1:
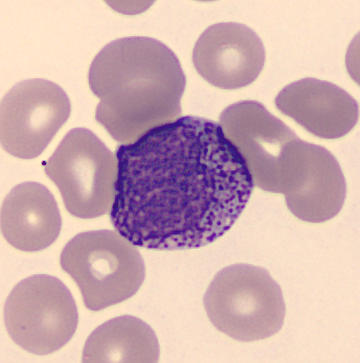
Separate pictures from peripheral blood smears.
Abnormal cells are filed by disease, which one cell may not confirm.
Myelocyte.
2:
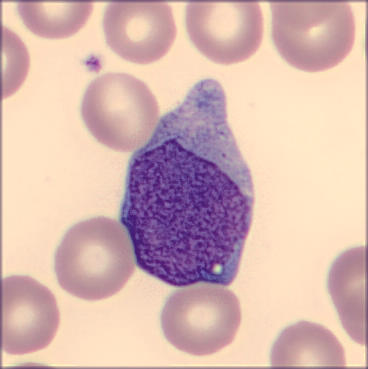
Monoblast.
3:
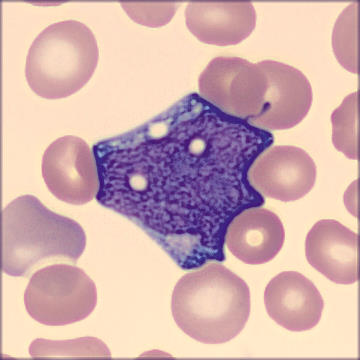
Lymphoblast.
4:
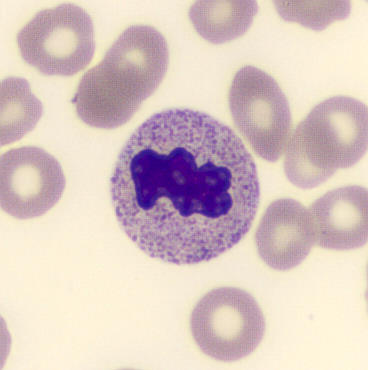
Neutrophil.